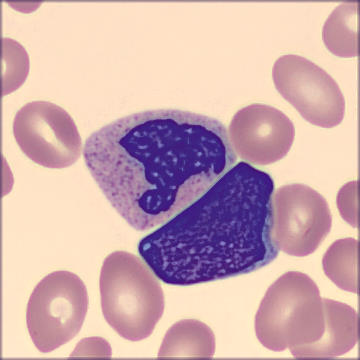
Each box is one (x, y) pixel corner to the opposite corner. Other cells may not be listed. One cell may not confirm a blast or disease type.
Microscope photo of a blood film.
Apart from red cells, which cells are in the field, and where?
Neutrophil: (67, 90) to (223, 211)
Undifferentiated blast: (137, 160) to (279, 288)